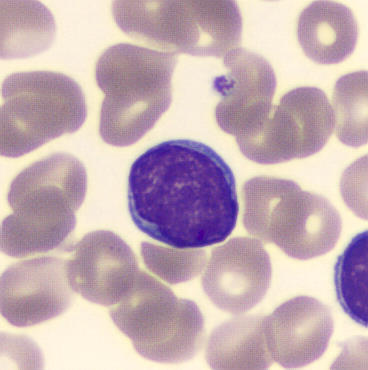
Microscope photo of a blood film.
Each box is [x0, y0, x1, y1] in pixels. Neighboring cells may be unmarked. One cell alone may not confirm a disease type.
Marginal zone lymphoma cell: [127, 137, 239, 250]